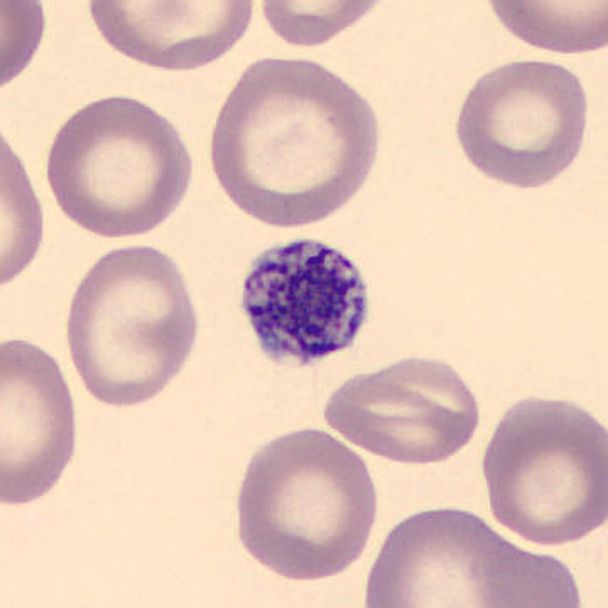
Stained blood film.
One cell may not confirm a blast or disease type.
Giant platelet.